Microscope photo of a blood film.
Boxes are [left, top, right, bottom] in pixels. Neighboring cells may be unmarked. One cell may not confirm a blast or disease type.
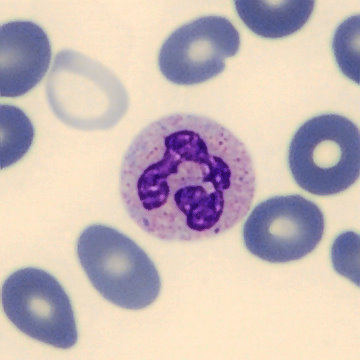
Neutrophil: [117, 110, 257, 244]